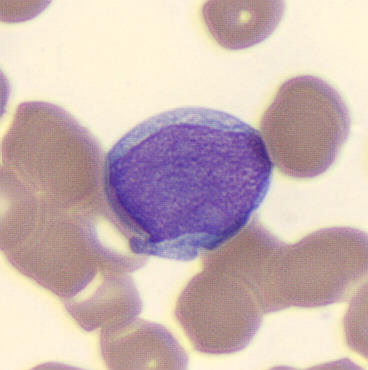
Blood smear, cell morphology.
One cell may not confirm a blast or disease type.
Classified as a monoblast.